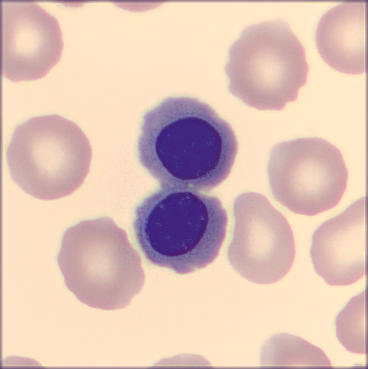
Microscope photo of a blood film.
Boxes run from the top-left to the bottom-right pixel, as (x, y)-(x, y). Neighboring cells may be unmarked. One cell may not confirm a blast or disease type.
Erythroblast: (132, 187)-(228, 273)
Erythroblast: (135, 94)-(238, 191)